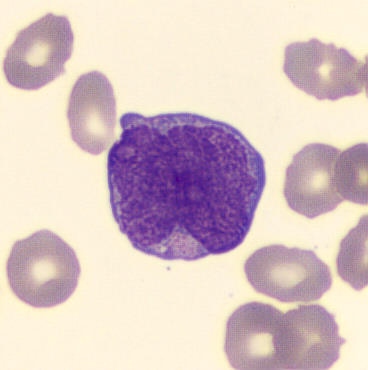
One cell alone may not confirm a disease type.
Peripheral blood smear.
Acute promyelocytic leukemia (AML-M3) cell.